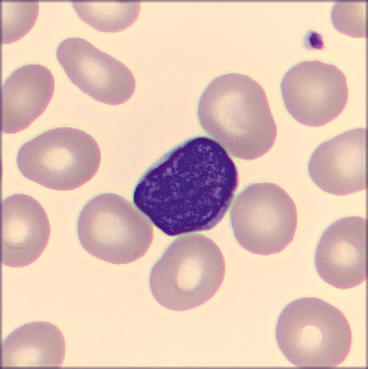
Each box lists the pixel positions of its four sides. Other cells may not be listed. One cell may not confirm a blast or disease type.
Blood smear, cell morphology.
Chronic lymphocytic leukemia cell: left=131, top=134, right=239, bottom=236